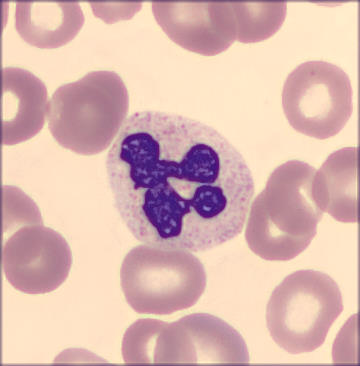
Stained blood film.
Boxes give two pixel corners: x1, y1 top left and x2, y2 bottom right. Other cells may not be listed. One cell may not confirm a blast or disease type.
x1=104 y1=107 x2=254 y2=254: neutrophil